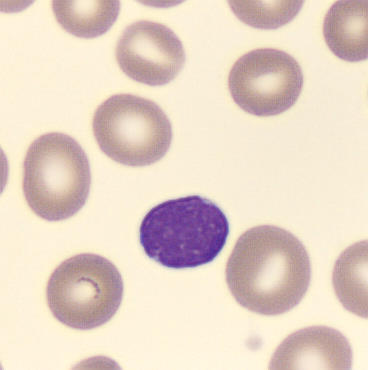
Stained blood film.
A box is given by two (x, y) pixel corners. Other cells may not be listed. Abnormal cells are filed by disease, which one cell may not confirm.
(137, 193)-(230, 271): follicular lymphoma cell